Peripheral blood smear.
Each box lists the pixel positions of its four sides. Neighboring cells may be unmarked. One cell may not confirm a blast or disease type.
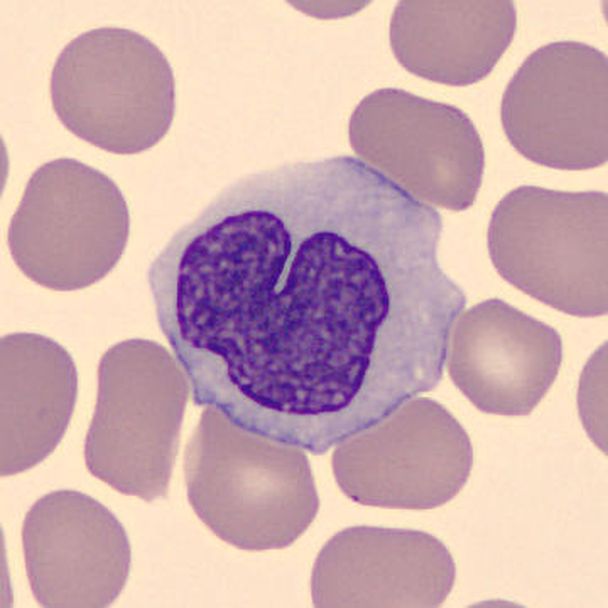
left=147, top=155, right=461, bottom=457: monocyte